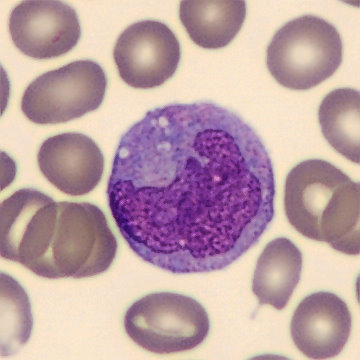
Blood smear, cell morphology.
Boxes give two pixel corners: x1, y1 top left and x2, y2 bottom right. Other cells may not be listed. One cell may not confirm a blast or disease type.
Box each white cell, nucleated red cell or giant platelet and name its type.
Monocyte: x1=104 y1=96 x2=279 y2=277